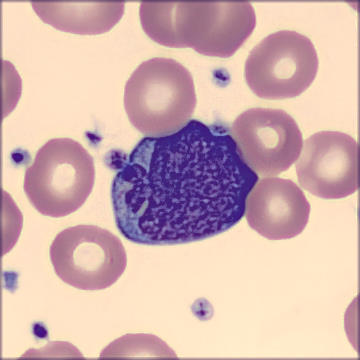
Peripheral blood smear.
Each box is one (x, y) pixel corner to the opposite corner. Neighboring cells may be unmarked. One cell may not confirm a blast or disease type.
Myeloblast: (109, 117) to (259, 247)